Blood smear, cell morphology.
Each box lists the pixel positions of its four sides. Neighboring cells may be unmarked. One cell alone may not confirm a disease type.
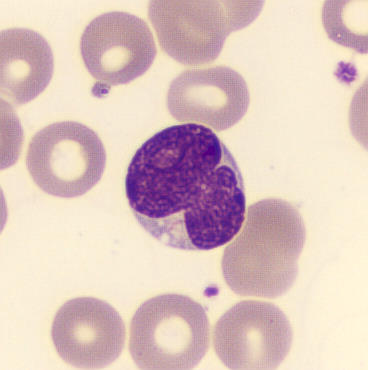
Myeloblast: left=122, top=121, right=248, bottom=252